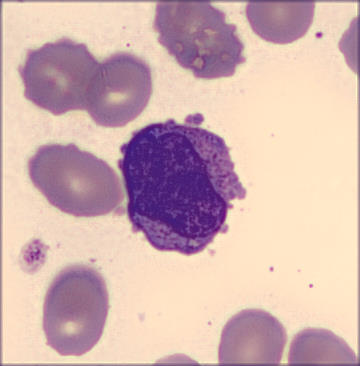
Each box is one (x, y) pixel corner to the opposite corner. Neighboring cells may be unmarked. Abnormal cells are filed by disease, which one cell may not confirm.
Stained blood film.
Acute promyelocytic leukemia (AML-M3) cell: (118, 115) to (245, 257)